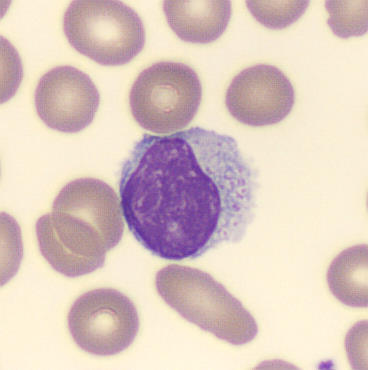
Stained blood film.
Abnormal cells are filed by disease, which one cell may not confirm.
Classified as a large granular lymphocyte.